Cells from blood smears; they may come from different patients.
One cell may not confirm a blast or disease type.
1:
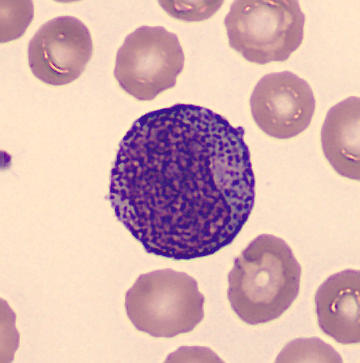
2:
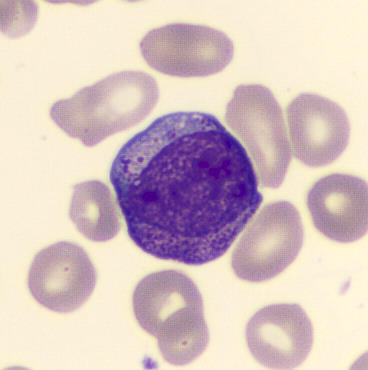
1: promyelocyte
2: promyelocyte